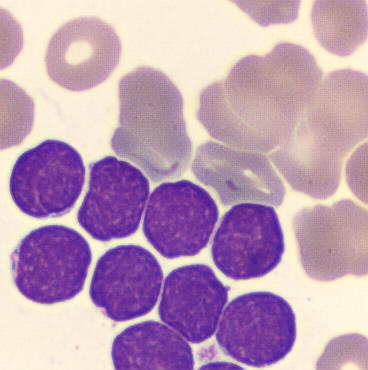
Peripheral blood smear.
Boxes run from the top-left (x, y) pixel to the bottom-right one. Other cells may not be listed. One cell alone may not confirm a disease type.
(6, 223) to (93, 305): follicular lymphoma cell
(7, 139) to (86, 218): follicular lymphoma cell
(77, 153) to (151, 240): follicular lymphoma cell
(142, 177) to (220, 259): follicular lymphoma cell
(206, 175) to (296, 269): follicular lymphoma cell
(213, 277) to (295, 364): follicular lymphoma cell
6 cells are marked: follicular lymphoma cell (6).